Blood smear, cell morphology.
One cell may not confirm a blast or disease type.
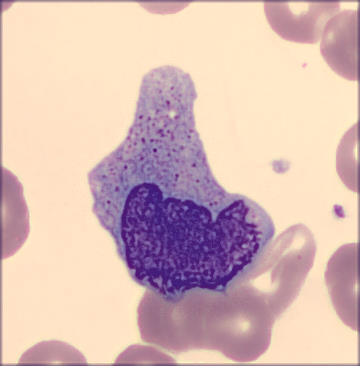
Monocyte.